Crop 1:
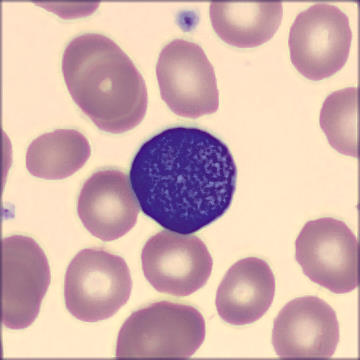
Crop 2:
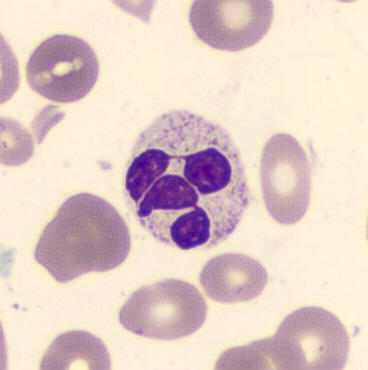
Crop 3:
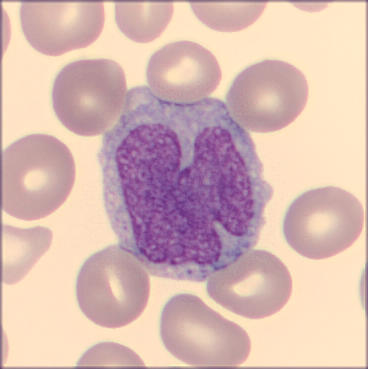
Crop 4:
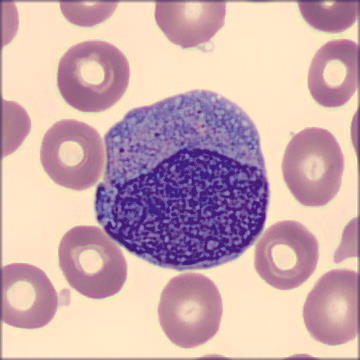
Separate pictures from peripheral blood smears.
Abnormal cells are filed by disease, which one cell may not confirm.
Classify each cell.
Crop 1: undifferentiated blast
Crop 2: neutrophil
Crop 3: monocyte
Crop 4: acute promyelocytic leukemia (AML-M3) cell